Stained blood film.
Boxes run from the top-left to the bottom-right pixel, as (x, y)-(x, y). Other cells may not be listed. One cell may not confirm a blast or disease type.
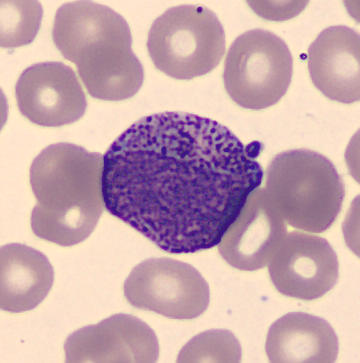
Promyelocyte: (99, 106)-(262, 253)